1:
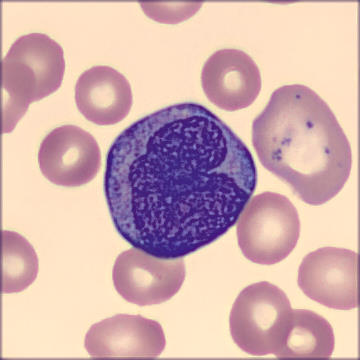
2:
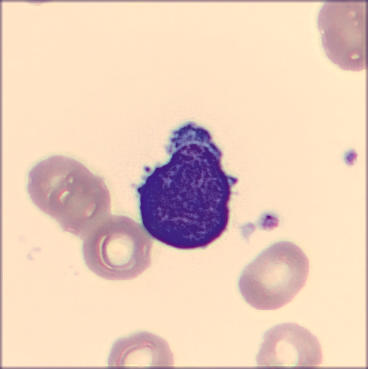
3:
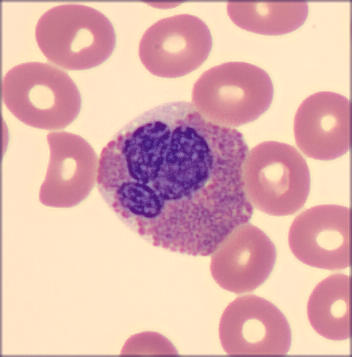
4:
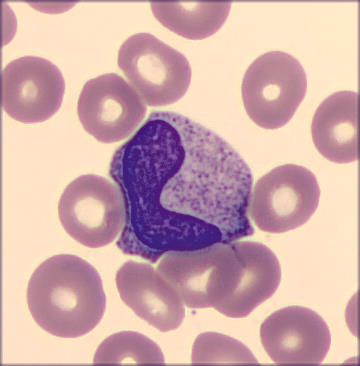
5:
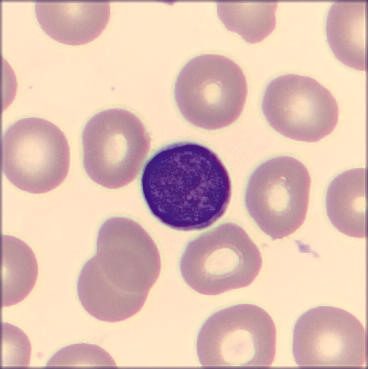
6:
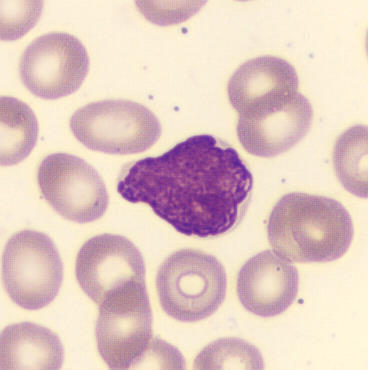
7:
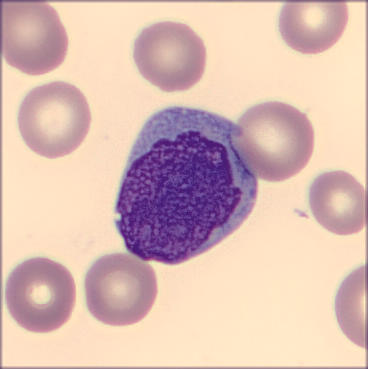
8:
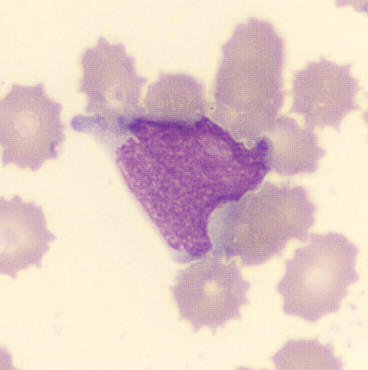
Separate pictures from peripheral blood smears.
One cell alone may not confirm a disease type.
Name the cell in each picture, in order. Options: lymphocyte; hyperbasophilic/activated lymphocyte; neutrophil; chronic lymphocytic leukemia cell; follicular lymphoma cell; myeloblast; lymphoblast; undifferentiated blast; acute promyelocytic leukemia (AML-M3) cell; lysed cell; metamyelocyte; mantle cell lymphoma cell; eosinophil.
1: acute promyelocytic leukemia (AML-M3) cell
2: lymphocyte
3: eosinophil
4: neutrophil
5: chronic lymphocytic leukemia cell
6: lymphoblast
7: myeloblast
8: undifferentiated blast